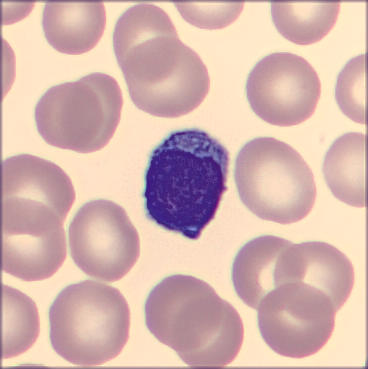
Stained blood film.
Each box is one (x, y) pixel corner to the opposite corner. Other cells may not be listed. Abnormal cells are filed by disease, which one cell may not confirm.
Lymphocyte: (141, 125) to (229, 239)